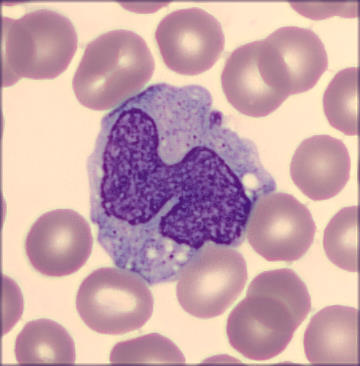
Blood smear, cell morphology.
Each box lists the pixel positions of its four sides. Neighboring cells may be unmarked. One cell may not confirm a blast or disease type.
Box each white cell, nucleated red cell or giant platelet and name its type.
Monocyte: left=85, top=80, right=267, bottom=288